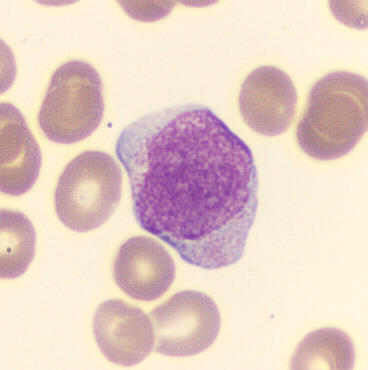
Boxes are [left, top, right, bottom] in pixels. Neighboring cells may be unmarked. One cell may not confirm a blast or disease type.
Microscope photo of a blood film.
Acute promyelocytic leukemia (AML-M3) cell: [116, 101, 261, 271]